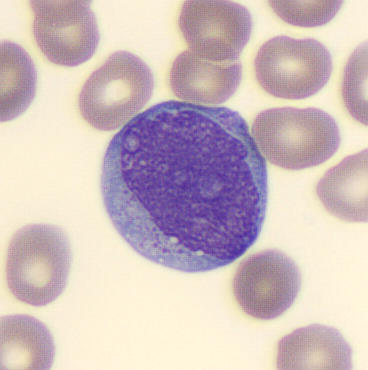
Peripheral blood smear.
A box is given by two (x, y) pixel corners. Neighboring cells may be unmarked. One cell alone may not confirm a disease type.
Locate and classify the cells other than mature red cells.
Myeloblast: (96, 97)-(273, 276)